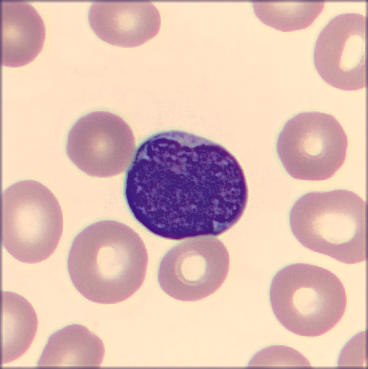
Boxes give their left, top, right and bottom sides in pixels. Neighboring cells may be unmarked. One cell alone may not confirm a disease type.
Stained blood film.
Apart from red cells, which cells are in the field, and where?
Lymphoblast: left=122, top=127, right=249, bottom=241